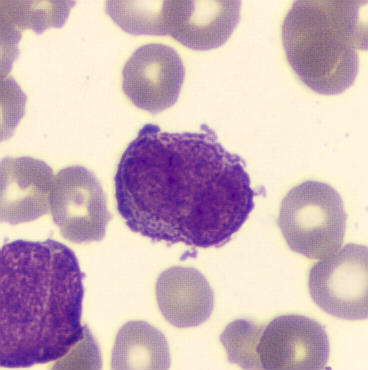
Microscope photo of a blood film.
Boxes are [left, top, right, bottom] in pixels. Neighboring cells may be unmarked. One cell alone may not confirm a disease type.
[108, 119, 256, 252]: acute promyelocytic leukemia (AML-M3) cell